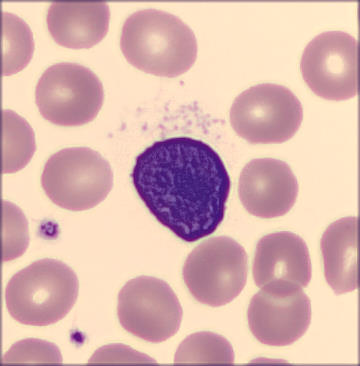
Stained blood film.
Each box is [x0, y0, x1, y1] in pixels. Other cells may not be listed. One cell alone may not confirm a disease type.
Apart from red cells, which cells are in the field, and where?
Lysed cell: [130, 134, 231, 243]